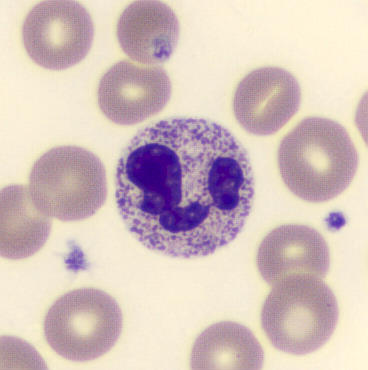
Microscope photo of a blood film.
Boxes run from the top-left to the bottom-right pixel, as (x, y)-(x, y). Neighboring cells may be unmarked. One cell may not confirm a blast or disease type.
Neutrophil: (112, 114)-(258, 262)